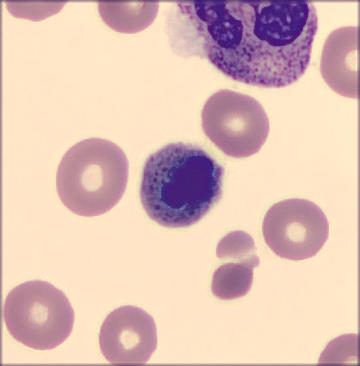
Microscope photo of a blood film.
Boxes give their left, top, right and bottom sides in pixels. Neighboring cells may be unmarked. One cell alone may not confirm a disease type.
Erythroblast: left=137, top=140, right=225, bottom=228
Neutrophil: left=178, top=0, right=327, bottom=82